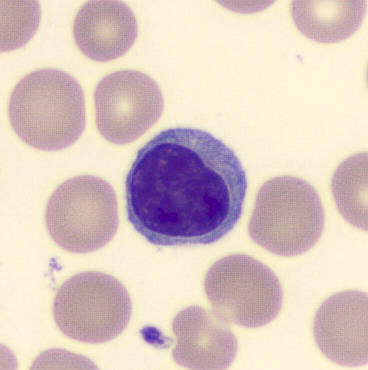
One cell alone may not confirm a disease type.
Blood smear, cell morphology.
This is a lymphocyte.